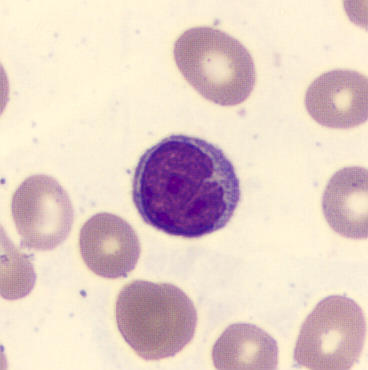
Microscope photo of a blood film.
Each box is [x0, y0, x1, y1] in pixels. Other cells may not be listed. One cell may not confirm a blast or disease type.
Lymphocyte: [130, 132, 243, 241]